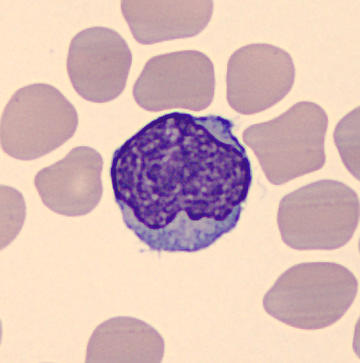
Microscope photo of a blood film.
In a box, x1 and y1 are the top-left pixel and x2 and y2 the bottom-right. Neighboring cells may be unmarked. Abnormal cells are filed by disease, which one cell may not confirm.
Mantle cell lymphoma cell: x1=108 y1=108 x2=254 y2=257